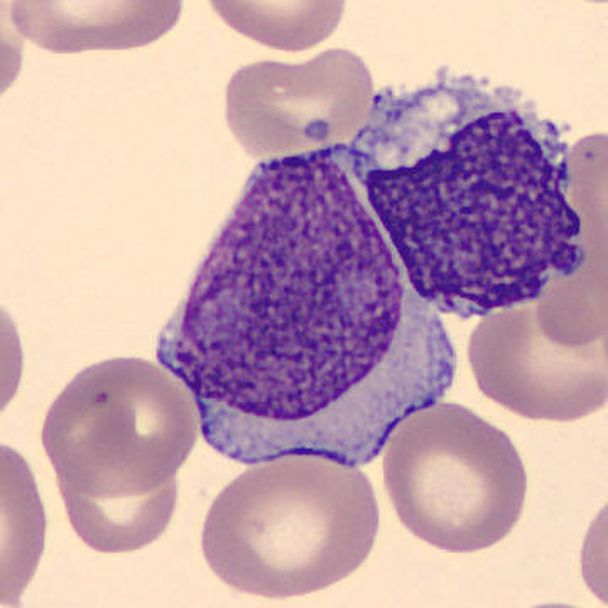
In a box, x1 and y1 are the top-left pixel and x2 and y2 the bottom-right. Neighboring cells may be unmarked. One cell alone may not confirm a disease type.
Microscope photo of a blood film.
x1=148 y1=141 x2=504 y2=545: myeloblast
x1=389 y1=132 x2=569 y2=316: myeloblast